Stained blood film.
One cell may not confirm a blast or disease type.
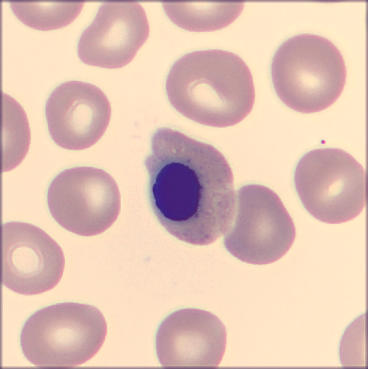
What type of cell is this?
Erythroblast.